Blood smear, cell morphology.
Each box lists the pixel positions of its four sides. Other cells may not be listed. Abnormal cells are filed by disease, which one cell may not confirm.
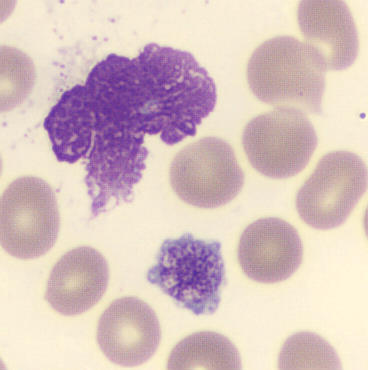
left=42, top=45, right=215, bottom=221: lysed cell
left=145, top=228, right=227, bottom=315: giant platelet